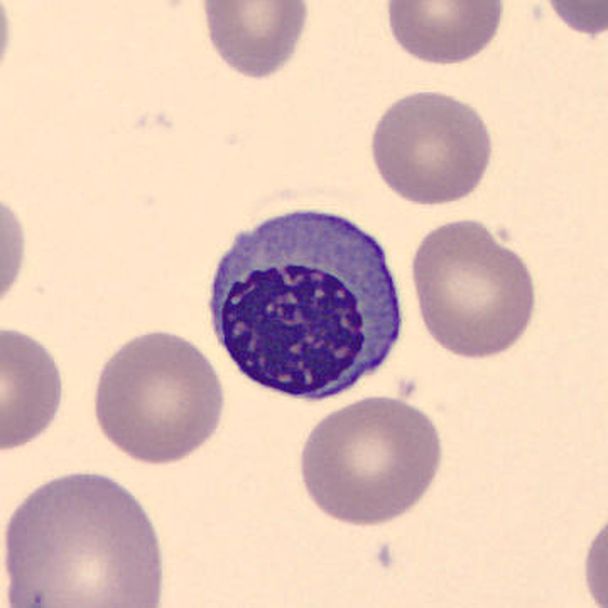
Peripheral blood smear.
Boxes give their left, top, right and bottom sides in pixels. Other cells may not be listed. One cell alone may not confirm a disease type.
left=209, top=207, right=402, bottom=402: erythroblast